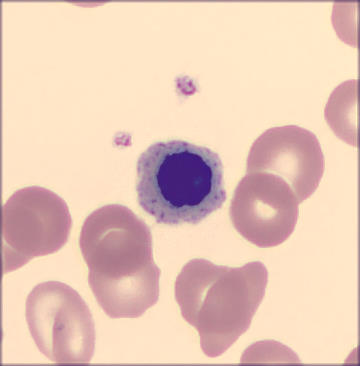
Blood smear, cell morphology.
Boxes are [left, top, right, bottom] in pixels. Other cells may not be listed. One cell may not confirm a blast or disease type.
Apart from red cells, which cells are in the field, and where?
Erythroblast: [134, 136, 227, 225]